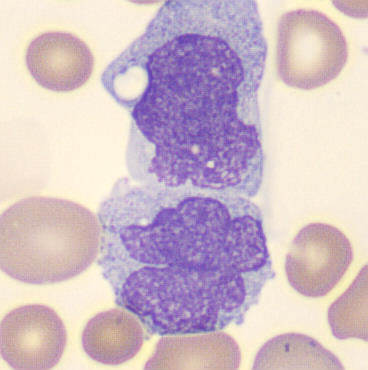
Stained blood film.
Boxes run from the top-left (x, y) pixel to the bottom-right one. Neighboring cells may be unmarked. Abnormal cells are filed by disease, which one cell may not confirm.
Monocyte: (92, 171) to (279, 337)
Monocyte: (99, 1) to (276, 199)